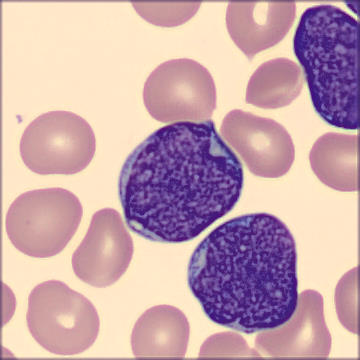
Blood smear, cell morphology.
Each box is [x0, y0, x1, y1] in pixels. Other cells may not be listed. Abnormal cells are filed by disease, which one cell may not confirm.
Undifferentiated blast: [117, 120, 245, 244]
Undifferentiated blast: [187, 210, 300, 332]
Monoblast: [280, 2, 360, 144]
3 cells are marked: undifferentiated blast (2) and monoblast (1).